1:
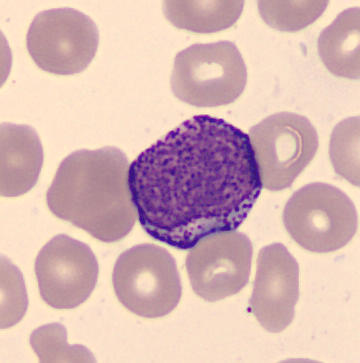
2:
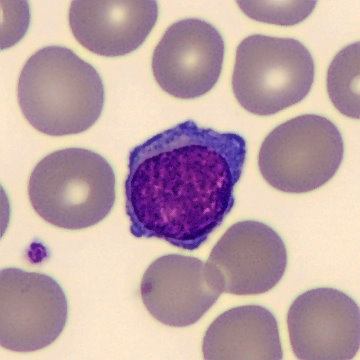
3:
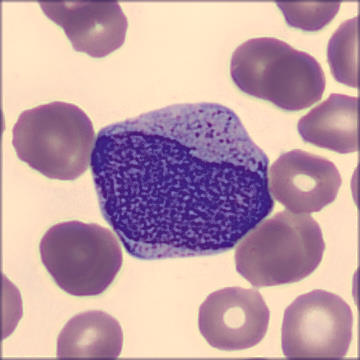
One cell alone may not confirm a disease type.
Separate pictures from peripheral blood smears.
1: myelocyte
2: lymphocyte
3: acute promyelocytic leukemia (AML-M3) cell